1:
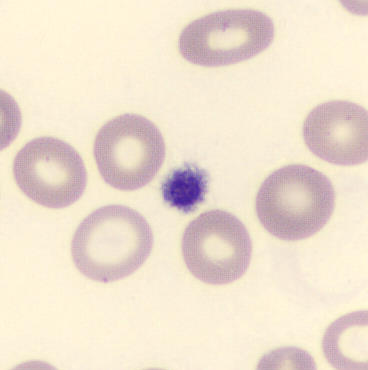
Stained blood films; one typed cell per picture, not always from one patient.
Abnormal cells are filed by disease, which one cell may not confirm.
Giant platelet.
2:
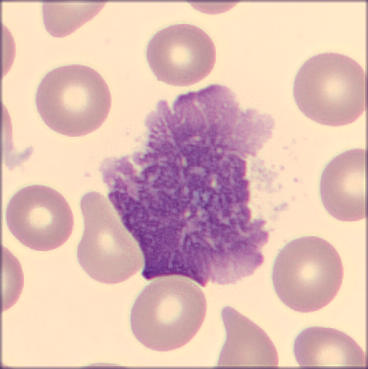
Lysed cell.
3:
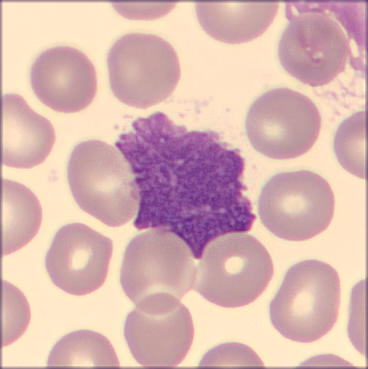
Lysed cell.